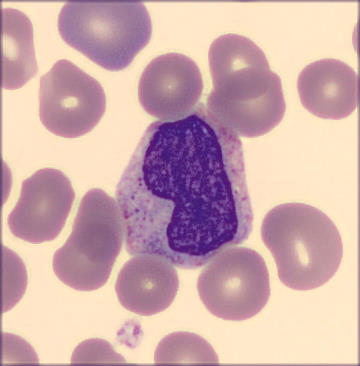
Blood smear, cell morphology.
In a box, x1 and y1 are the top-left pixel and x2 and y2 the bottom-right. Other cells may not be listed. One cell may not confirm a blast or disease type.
Metamyelocyte: x1=114 y1=107 x2=254 y2=270